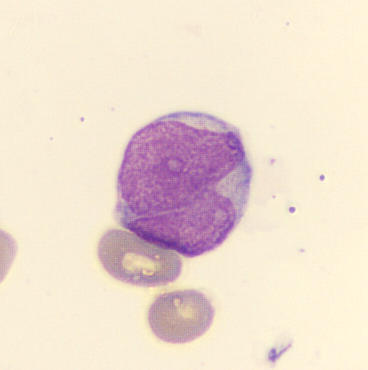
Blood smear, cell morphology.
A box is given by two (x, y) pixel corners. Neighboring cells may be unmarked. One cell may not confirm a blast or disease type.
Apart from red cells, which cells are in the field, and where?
Acute promyelocytic leukemia (AML-M3) cell: (111, 106)-(255, 258)